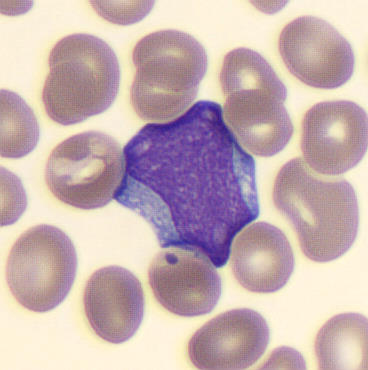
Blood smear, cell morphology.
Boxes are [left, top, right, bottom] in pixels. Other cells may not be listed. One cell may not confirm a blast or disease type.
Undifferentiated blast: [113, 99, 261, 269]